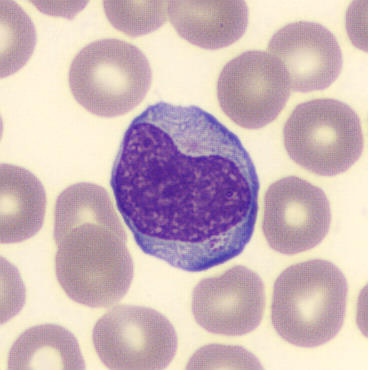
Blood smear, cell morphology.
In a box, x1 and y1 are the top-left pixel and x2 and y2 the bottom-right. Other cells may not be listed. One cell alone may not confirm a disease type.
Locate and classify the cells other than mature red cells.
Hyperbasophilic/activated lymphocyte: x1=108 y1=100 x2=263 y2=274